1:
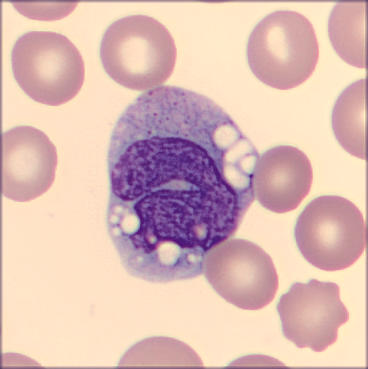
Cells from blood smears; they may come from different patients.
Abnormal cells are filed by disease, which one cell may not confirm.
Monocyte.
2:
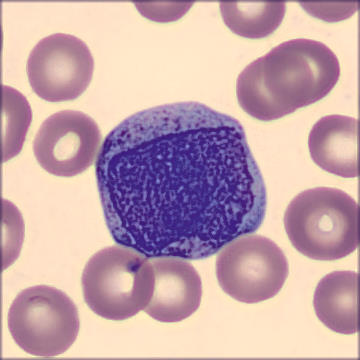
Acute promyelocytic leukemia (AML-M3) cell.